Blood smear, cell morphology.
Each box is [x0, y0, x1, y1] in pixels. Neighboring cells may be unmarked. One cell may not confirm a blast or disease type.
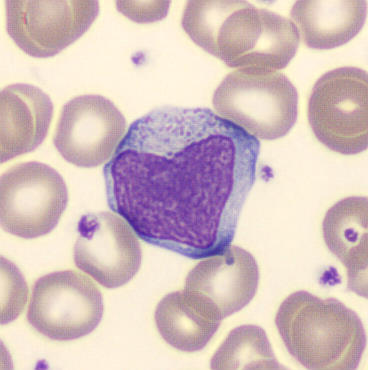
Hyperbasophilic/activated lymphocyte: [101, 101, 261, 260]